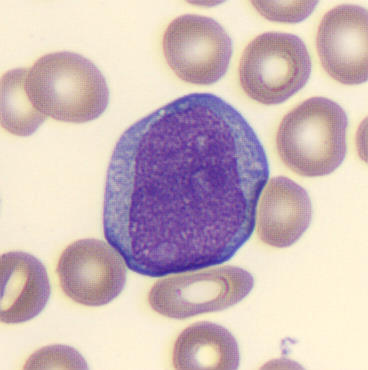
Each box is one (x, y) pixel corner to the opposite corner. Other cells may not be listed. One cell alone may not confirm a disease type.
Peripheral blood smear.
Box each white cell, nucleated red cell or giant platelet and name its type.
Myeloblast: (97, 88) to (274, 277)